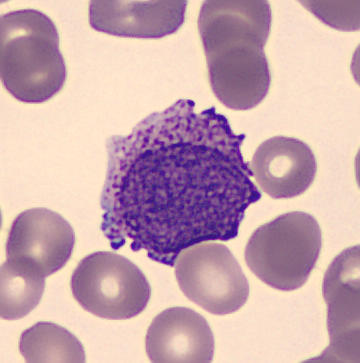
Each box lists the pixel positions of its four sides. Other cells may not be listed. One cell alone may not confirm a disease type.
Blood smear, cell morphology.
left=97, top=99, right=258, bottom=268: acute promyelocytic leukemia (AML-M3) cell